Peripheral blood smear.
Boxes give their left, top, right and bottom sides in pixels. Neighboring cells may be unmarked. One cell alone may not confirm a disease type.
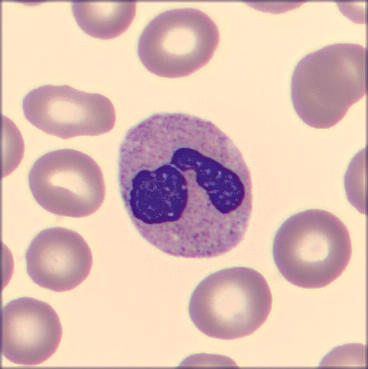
Neutrophil: left=115, top=110, right=255, bottom=261